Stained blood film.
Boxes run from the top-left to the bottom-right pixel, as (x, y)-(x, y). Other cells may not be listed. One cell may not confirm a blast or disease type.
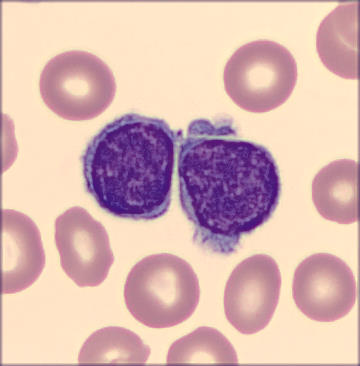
Chronic lymphocytic leukemia cell: (81, 112)-(176, 220)
Chronic lymphocytic leukemia cell: (175, 117)-(281, 256)